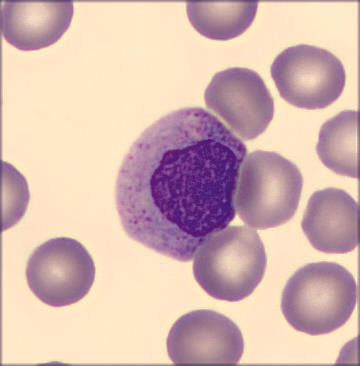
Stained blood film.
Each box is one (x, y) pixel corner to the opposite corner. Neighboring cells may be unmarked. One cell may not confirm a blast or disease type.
Myelocyte: (112, 108) to (249, 262)